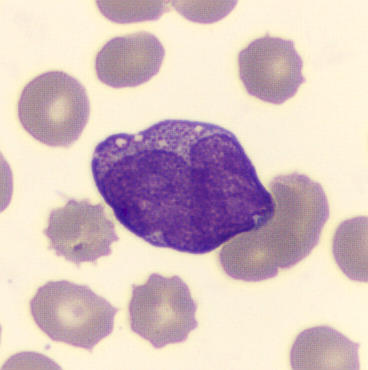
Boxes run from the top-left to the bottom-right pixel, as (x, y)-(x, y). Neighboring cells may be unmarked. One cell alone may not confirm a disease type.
Peripheral blood smear.
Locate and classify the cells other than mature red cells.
Acute promyelocytic leukemia (AML-M3) cell: (89, 115)-(271, 257)